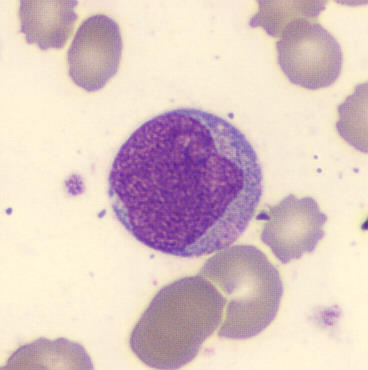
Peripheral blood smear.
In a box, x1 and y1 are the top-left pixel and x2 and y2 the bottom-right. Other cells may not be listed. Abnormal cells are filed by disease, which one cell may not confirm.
Monoblast: x1=104 y1=104 x2=265 y2=258